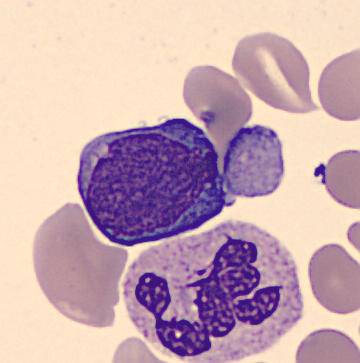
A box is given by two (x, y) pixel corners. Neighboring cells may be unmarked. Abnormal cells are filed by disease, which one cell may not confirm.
Peripheral blood smear.
Myeloblast: (74, 115)-(228, 248)